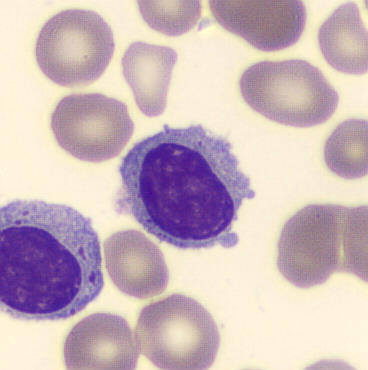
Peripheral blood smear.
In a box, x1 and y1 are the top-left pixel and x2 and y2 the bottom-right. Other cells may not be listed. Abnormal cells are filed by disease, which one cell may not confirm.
Large granular lymphocyte: x1=1 y1=196 x2=104 y2=324
Lymphocyte: x1=113 y1=122 x2=253 y2=251